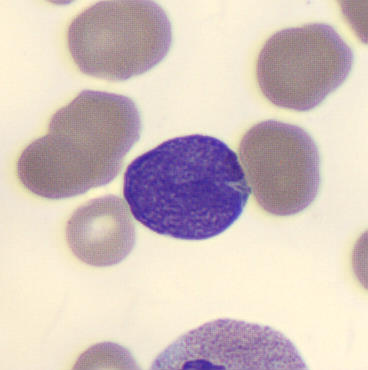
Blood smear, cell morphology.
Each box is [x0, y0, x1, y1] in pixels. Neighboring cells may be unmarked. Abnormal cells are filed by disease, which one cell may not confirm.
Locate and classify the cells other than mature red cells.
Undifferentiated blast: [122, 131, 252, 243]